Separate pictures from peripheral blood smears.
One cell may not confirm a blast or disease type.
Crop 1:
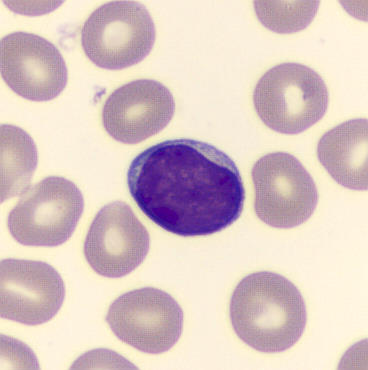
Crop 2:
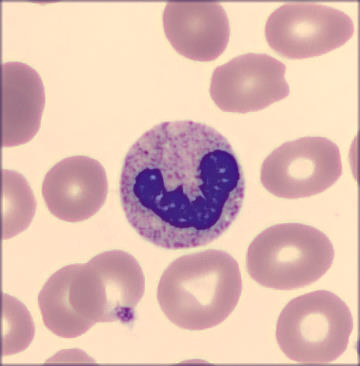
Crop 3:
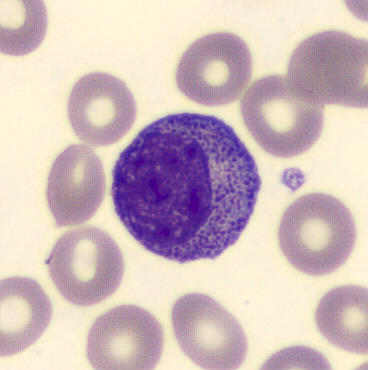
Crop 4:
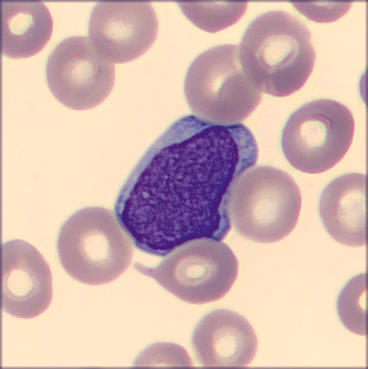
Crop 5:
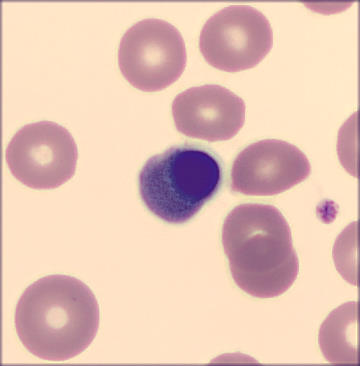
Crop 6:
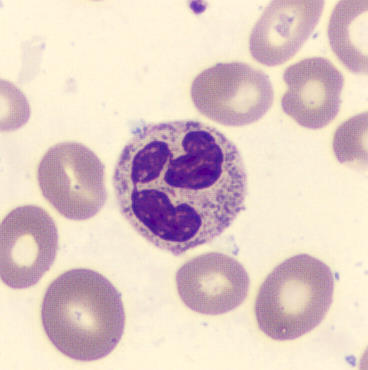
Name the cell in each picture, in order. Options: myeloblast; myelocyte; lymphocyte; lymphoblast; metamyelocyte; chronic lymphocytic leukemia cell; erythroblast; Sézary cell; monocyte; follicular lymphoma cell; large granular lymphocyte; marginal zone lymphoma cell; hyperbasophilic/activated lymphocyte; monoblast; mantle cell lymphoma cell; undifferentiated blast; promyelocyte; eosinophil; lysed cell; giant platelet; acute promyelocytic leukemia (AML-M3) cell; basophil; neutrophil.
Crop 1: chronic lymphocytic leukemia cell
Crop 2: neutrophil
Crop 3: promyelocyte
Crop 4: undifferentiated blast
Crop 5: erythroblast
Crop 6: neutrophil